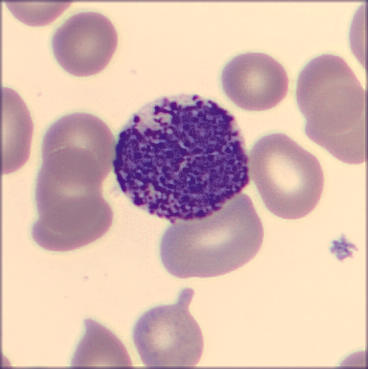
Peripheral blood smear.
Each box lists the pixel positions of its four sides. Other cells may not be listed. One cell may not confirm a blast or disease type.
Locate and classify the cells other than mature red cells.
Basophil: left=110, top=90, right=248, bottom=223